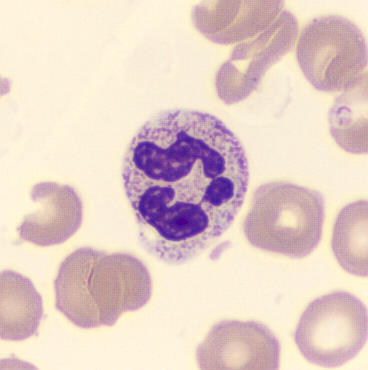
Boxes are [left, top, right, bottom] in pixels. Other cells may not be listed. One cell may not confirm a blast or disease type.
Microscope photo of a blood film.
[120, 106, 254, 266]: neutrophil